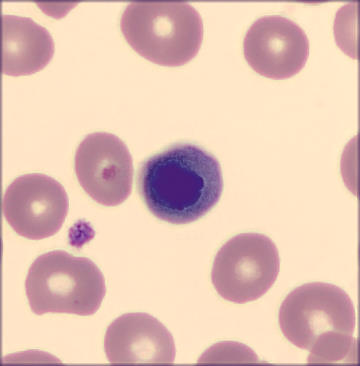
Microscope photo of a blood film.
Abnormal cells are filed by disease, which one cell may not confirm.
The cell is an erythroblast.